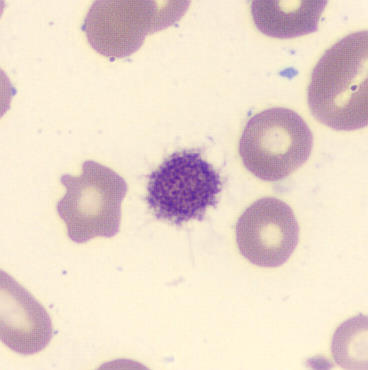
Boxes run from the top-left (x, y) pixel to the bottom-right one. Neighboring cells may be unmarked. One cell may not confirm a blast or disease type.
Stained blood film.
Giant platelet: (140, 147) to (225, 227)